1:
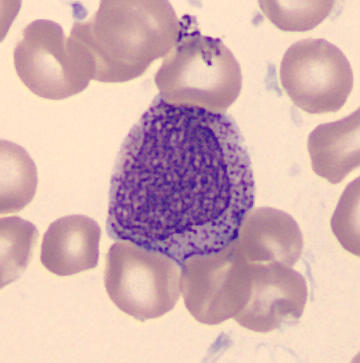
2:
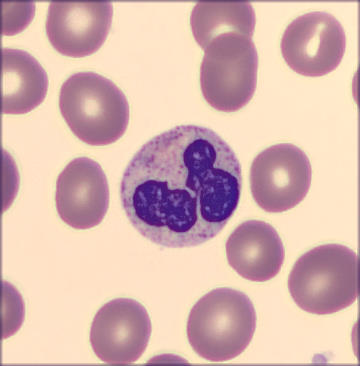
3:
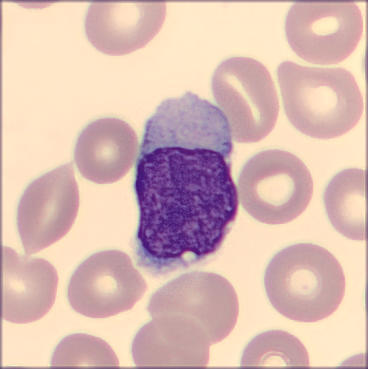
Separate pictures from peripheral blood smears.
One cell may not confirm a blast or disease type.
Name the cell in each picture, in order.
1: myelocyte
2: neutrophil
3: chronic lymphocytic leukemia cell